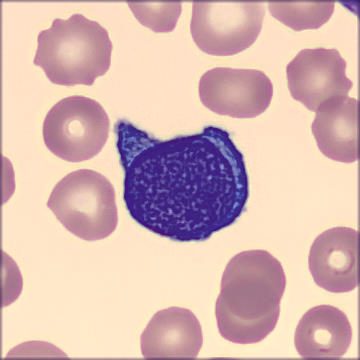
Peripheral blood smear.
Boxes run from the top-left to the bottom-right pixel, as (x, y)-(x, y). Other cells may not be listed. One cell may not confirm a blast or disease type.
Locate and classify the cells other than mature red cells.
Lymphoblast: (116, 120)-(252, 244)
Lymphoblast: (330, 0)-(359, 21)